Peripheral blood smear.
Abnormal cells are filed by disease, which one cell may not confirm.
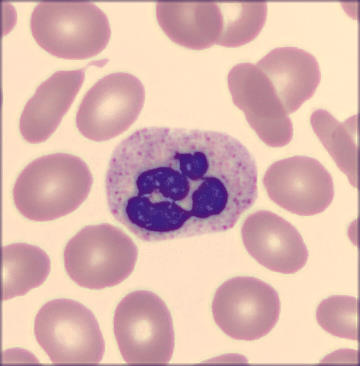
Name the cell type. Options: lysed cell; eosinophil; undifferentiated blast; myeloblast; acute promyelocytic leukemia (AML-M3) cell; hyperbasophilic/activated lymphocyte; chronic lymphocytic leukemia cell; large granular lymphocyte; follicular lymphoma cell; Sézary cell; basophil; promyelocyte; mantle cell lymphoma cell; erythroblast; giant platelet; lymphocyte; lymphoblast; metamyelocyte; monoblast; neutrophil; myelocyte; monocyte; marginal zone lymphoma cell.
Neutrophil.